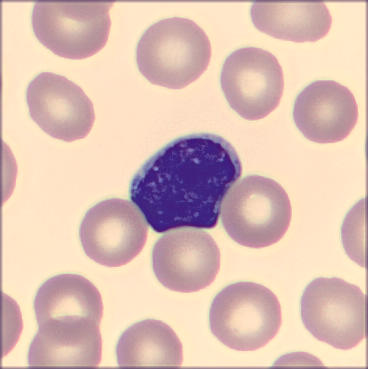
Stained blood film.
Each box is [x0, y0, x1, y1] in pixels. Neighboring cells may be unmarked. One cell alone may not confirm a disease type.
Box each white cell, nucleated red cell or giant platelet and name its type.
Chronic lymphocytic leukemia cell: [127, 130, 242, 231]